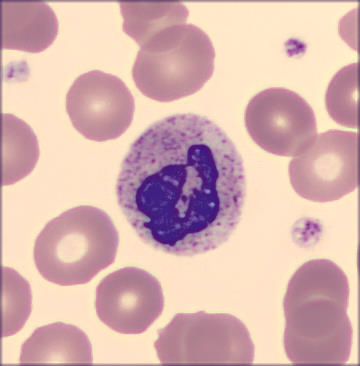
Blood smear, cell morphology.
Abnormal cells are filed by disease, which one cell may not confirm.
Neutrophil.